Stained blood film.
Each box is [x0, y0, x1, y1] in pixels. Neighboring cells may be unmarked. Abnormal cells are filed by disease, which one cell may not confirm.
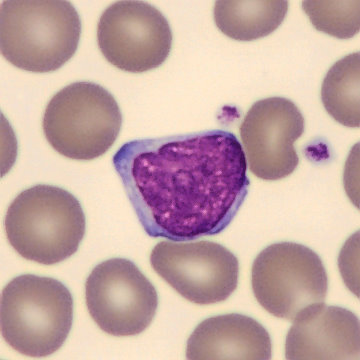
Follicular lymphoma cell: [111, 127, 252, 243]